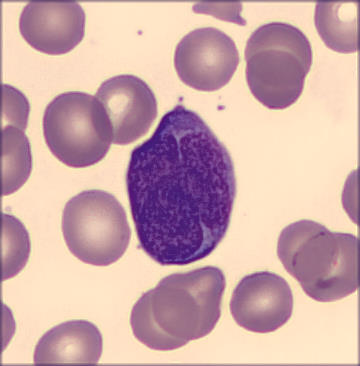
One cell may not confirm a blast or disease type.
Peripheral blood smear.
Acute promyelocytic leukemia (AML-M3) cell.